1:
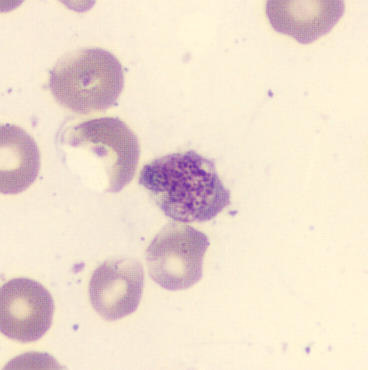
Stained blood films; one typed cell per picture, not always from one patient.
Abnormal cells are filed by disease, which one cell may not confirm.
Giant platelet.
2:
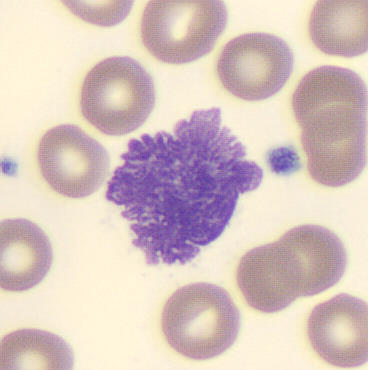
Lysed cell.
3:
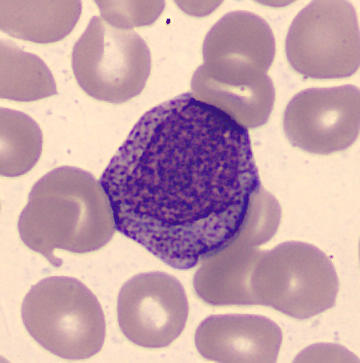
Promyelocyte.
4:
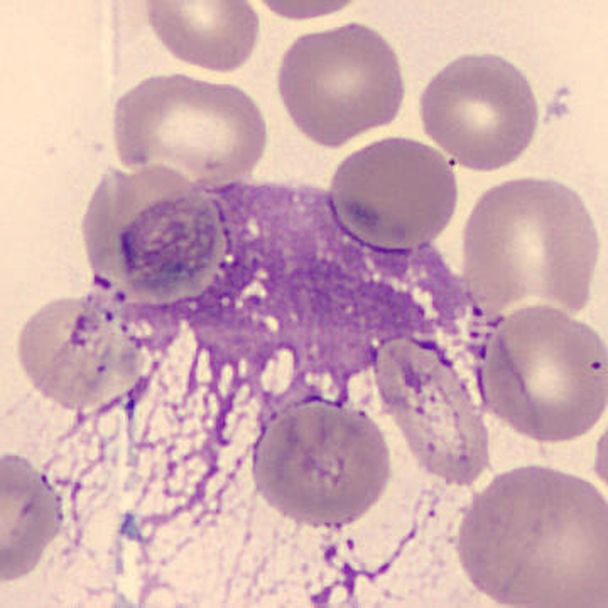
Lysed cell.
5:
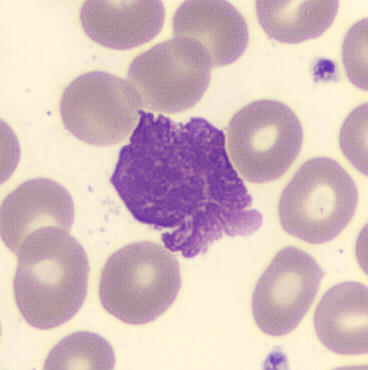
Lysed cell.
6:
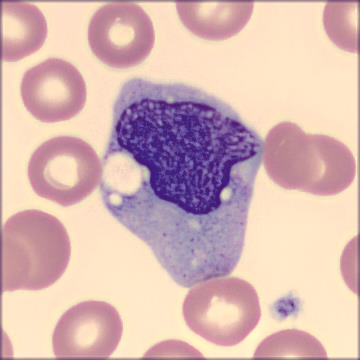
Monocyte.